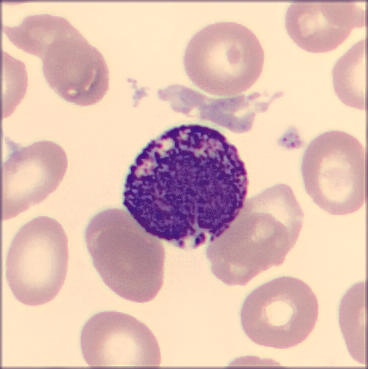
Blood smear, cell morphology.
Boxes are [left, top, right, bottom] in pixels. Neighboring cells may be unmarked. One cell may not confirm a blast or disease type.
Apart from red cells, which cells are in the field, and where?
Basophil: [120, 124, 249, 247]